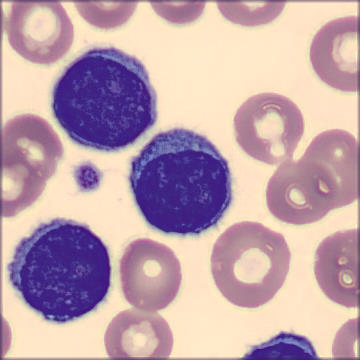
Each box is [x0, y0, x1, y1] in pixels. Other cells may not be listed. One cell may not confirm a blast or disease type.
Blood smear, cell morphology.
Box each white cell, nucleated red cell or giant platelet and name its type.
3 cells are marked: lymphocyte (3).
Lymphocyte: [6, 216, 113, 324]
Lymphocyte: [48, 43, 157, 152]
Lymphocyte: [128, 125, 235, 236]